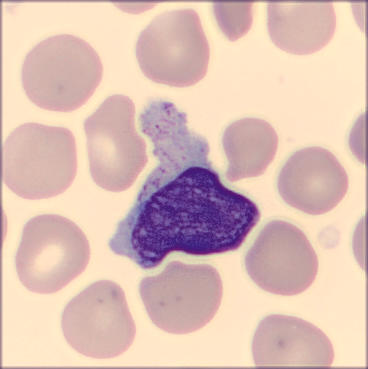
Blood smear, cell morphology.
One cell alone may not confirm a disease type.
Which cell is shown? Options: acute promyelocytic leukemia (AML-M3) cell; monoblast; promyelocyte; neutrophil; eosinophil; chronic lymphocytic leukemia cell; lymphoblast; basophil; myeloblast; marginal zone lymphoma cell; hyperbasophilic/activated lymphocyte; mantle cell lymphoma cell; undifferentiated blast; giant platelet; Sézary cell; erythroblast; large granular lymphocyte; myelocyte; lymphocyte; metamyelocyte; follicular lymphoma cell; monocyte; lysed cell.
This is a large granular lymphocyte.